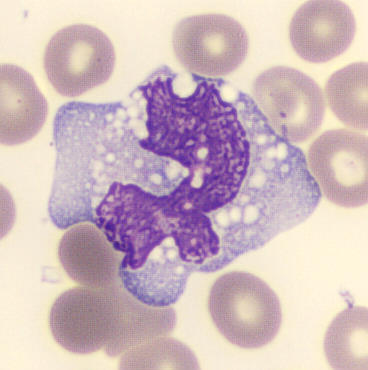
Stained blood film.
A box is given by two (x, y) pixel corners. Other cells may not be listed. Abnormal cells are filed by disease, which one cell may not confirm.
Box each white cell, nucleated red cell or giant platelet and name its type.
Monocyte: (89, 62)-(315, 300)